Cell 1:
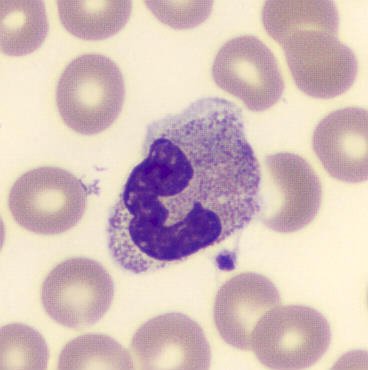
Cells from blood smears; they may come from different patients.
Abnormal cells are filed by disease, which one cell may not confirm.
Neutrophil.
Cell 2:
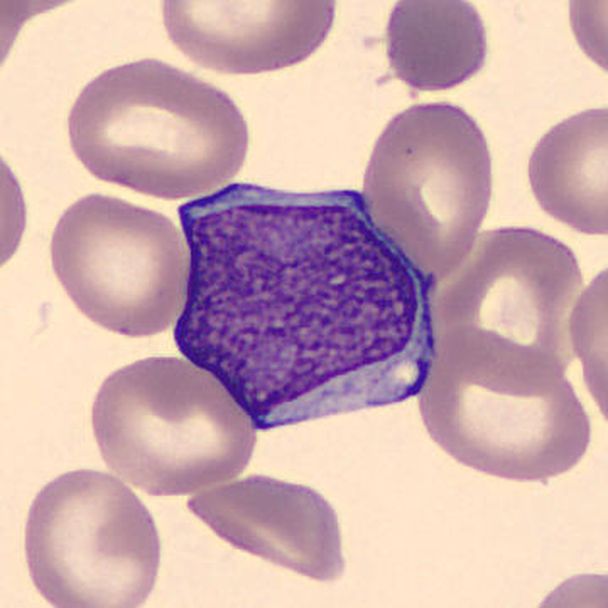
Myeloblast.
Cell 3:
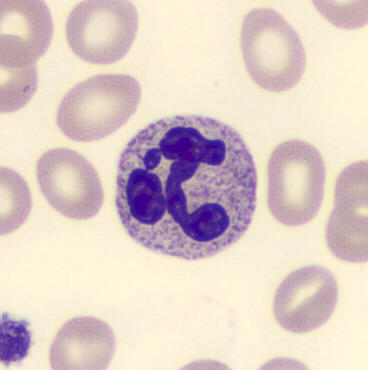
Neutrophil.